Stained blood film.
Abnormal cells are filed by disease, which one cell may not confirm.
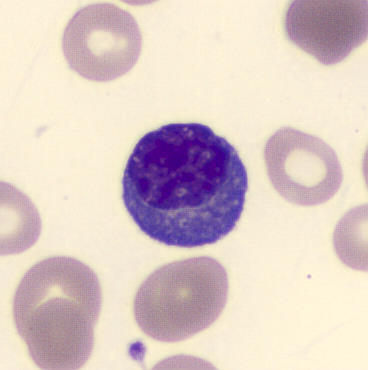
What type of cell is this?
This is a hyperbasophilic/activated lymphocyte.